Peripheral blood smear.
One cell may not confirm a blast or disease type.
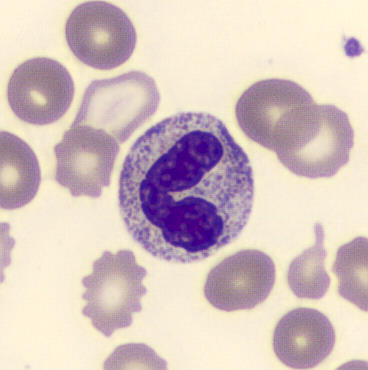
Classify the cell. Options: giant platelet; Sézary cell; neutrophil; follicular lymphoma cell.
This is a neutrophil.